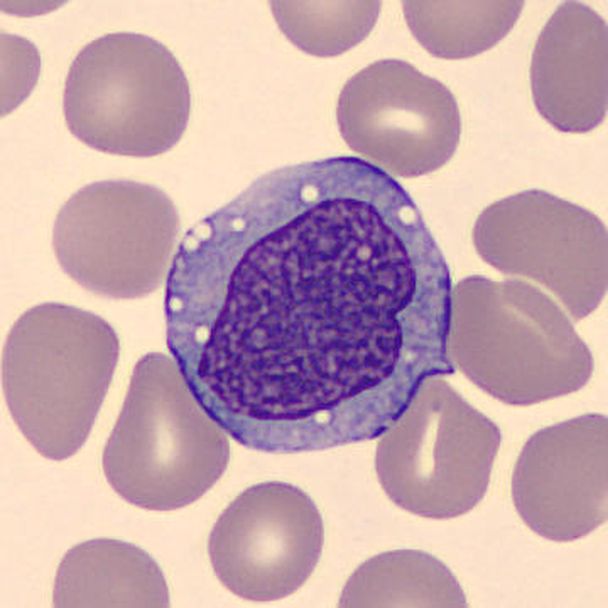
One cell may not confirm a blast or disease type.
Blood smear, cell morphology.
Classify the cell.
Monocyte.